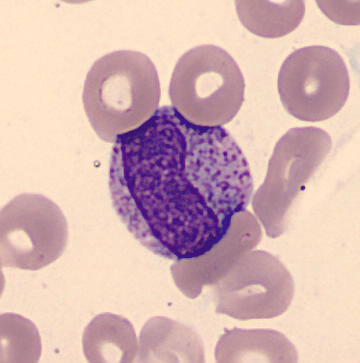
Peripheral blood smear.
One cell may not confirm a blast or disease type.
The cell is a metamyelocyte.